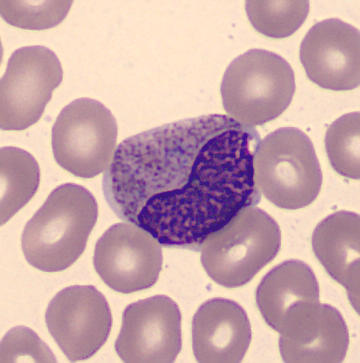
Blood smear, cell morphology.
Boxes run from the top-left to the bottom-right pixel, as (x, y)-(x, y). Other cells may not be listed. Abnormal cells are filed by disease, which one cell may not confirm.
Metamyelocyte: (103, 111)-(262, 252)